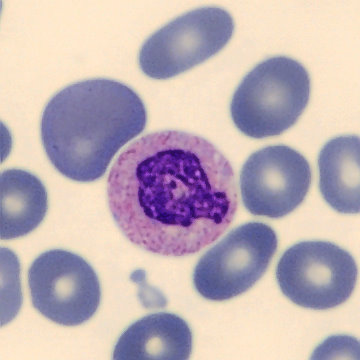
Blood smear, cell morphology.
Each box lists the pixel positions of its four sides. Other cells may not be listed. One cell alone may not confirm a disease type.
Neutrophil: left=104, top=127, right=238, bottom=260